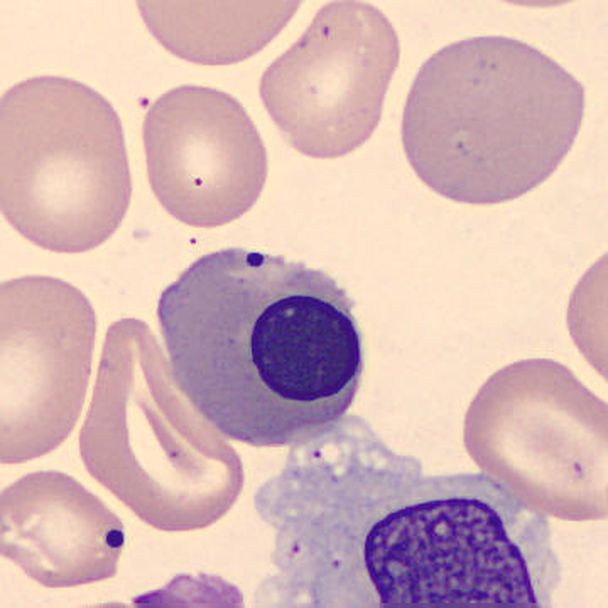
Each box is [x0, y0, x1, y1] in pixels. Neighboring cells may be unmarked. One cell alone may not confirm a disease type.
Microscope photo of a blood film.
Erythroblast: [155, 244, 367, 449]